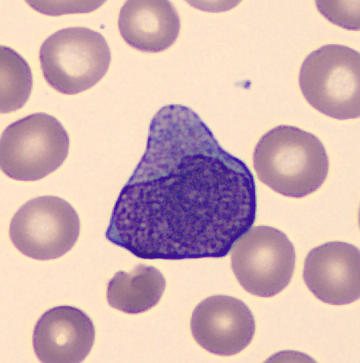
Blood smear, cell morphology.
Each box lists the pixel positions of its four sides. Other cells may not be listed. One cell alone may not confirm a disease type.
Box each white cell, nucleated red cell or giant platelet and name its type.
Acute promyelocytic leukemia (AML-M3) cell: left=103, top=104, right=258, bottom=259